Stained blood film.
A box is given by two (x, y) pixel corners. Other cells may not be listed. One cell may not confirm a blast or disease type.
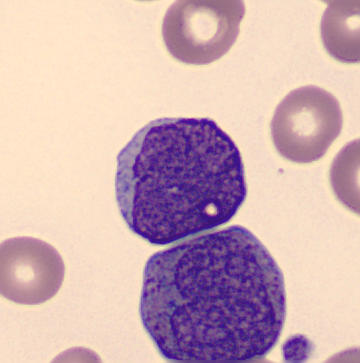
Monoblast: (113, 113)-(247, 248)
Monoblast: (135, 225)-(287, 363)